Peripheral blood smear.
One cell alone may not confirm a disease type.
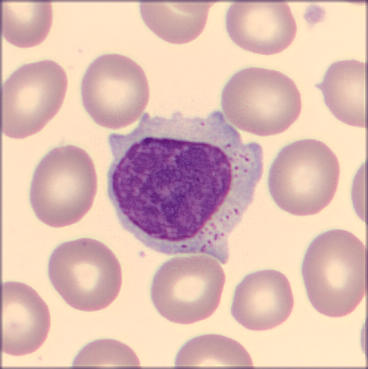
This is a large granular lymphocyte.